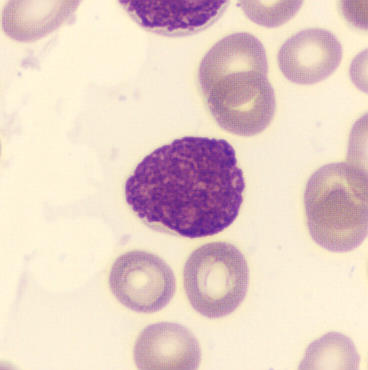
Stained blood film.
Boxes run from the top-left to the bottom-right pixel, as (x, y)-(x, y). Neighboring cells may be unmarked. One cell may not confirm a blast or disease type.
Lymphoblast: (124, 134)-(247, 241)